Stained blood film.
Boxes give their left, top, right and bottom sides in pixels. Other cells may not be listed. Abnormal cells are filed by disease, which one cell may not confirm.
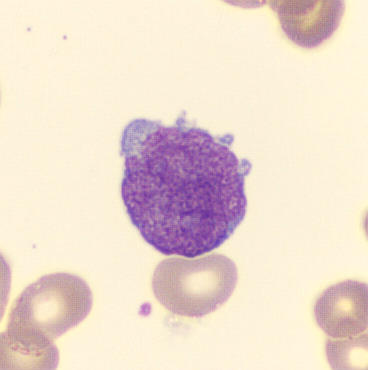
Acute promyelocytic leukemia (AML-M3) cell: left=114, top=115, right=251, bottom=260